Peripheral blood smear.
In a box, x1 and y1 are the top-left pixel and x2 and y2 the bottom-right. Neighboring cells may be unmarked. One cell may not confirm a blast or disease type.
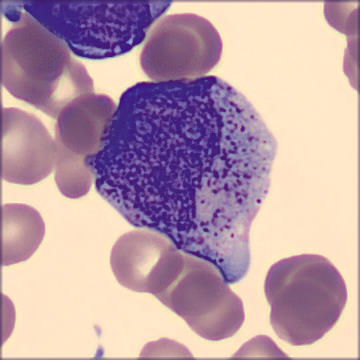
Acute promyelocytic leukemia (AML-M3) cell: x1=90 y1=74 x2=275 y2=283